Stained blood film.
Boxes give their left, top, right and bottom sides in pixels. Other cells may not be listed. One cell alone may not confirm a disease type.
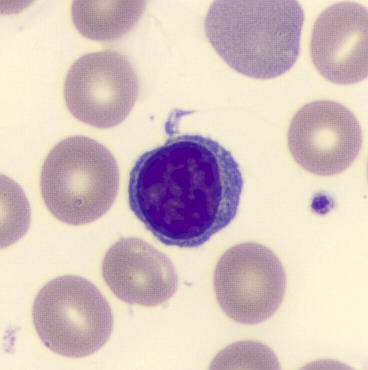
left=126, top=135, right=244, bottom=248: lymphocyte